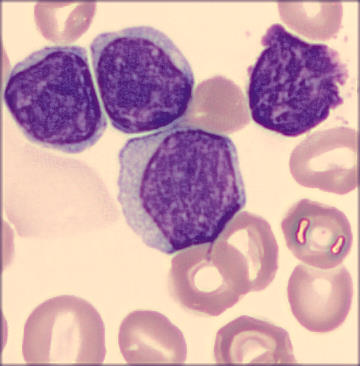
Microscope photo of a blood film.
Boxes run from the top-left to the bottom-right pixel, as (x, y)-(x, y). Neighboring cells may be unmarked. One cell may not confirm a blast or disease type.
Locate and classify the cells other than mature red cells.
Chronic lymphocytic leukemia cell: (3, 43)-(106, 154)
Chronic lymphocytic leukemia cell: (90, 24)-(194, 134)
Chronic lymphocytic leukemia cell: (115, 124)-(246, 255)
Lysed cell: (247, 14)-(351, 140)
4 cells are marked: chronic lymphocytic leukemia cell (3) and lysed cell (1).